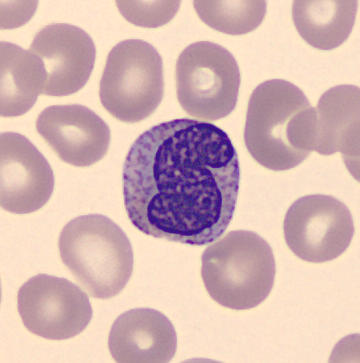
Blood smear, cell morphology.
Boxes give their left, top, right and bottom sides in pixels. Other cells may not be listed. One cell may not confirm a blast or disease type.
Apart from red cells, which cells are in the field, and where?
Metamyelocyte: left=120, top=117, right=242, bottom=246